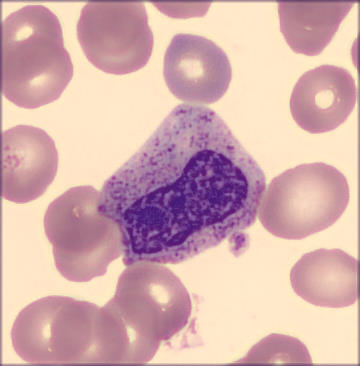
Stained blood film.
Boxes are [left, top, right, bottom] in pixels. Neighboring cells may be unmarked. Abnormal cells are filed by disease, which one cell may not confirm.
Metamyelocyte: [98, 105, 266, 266]